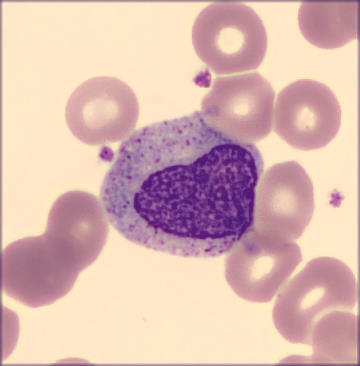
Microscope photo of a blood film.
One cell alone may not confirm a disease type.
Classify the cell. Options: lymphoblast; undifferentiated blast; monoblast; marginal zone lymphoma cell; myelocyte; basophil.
The cell is a myelocyte.